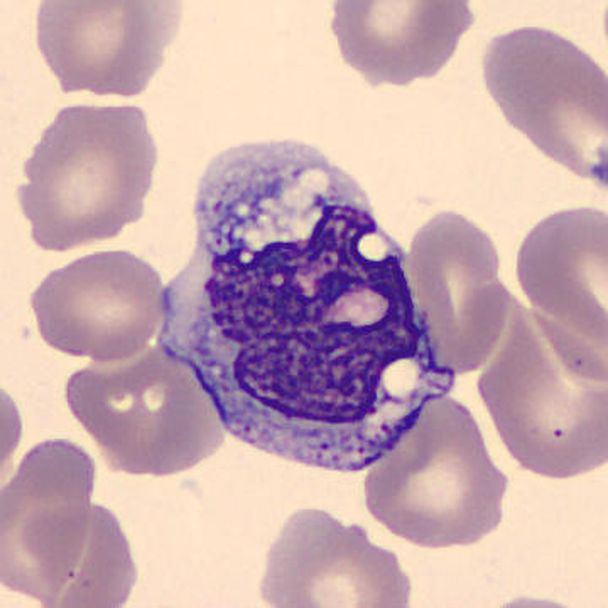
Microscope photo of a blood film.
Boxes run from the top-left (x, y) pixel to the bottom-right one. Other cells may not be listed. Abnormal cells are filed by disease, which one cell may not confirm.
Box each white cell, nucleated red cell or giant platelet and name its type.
Monocyte: (158, 132) to (442, 474)